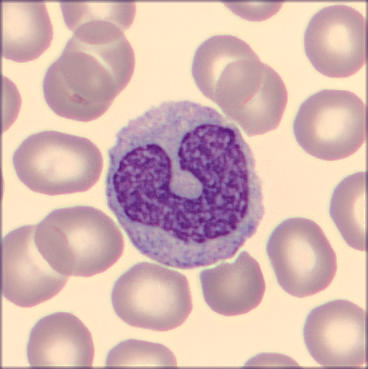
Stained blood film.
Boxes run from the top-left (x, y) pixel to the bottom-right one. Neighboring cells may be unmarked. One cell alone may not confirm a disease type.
Monocyte: (103, 99) to (264, 270)